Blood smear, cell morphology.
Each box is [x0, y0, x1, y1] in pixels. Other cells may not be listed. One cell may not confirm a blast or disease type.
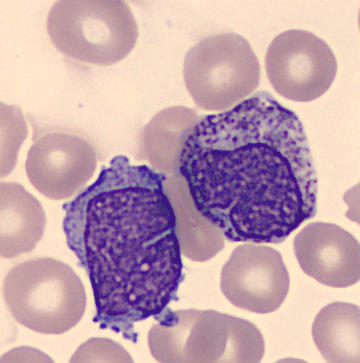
Monocyte: [55, 158, 164, 324]
Metamyelocyte: [173, 91, 319, 245]